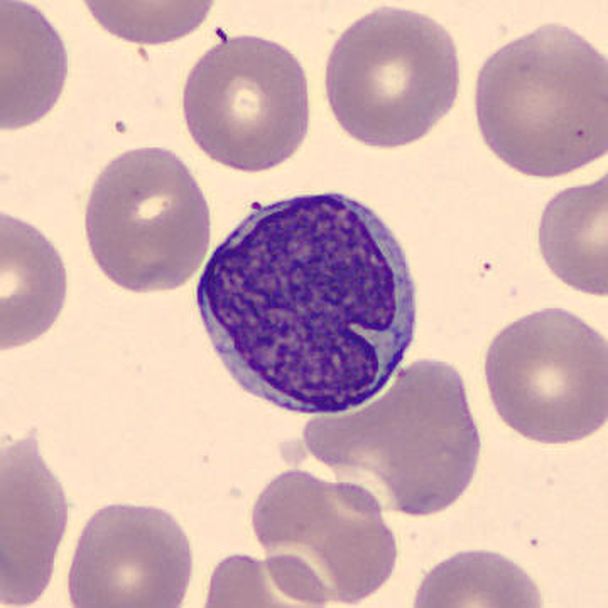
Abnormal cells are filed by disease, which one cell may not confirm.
Blood smear, cell morphology.
Cell type: marginal zone lymphoma cell.